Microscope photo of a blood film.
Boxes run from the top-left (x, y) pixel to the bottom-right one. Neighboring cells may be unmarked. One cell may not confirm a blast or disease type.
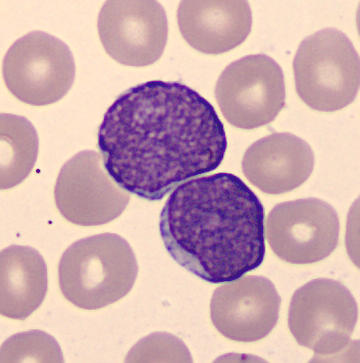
(95, 77) to (227, 201): mantle cell lymphoma cell
(156, 170) to (264, 284): lymphocyte